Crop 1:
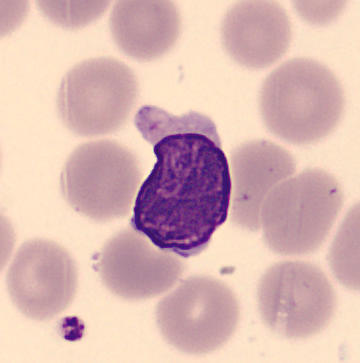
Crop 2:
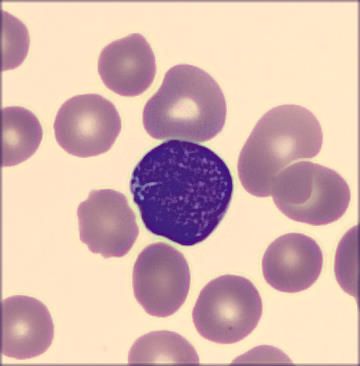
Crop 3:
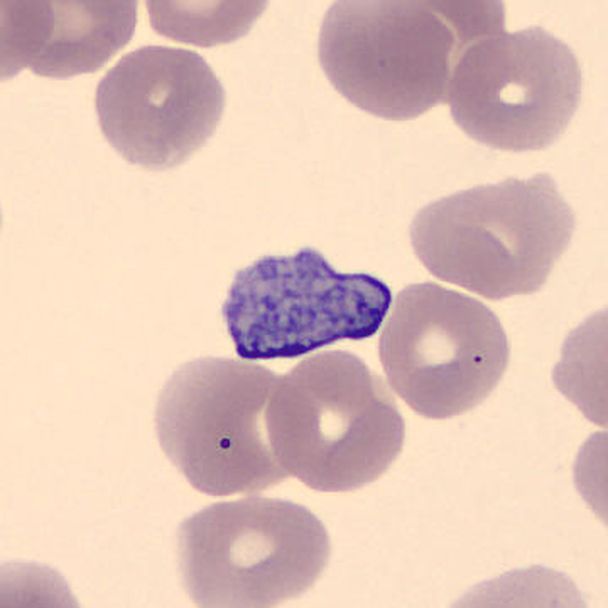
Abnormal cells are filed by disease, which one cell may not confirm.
Separate pictures from peripheral blood smears.
Crop 1: lymphocyte
Crop 2: follicular lymphoma cell
Crop 3: giant platelet